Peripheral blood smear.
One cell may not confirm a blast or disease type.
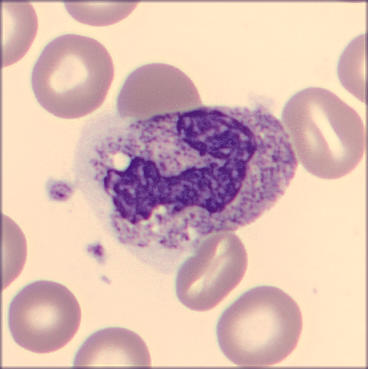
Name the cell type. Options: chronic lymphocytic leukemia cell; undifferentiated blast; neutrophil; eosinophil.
This is a neutrophil.